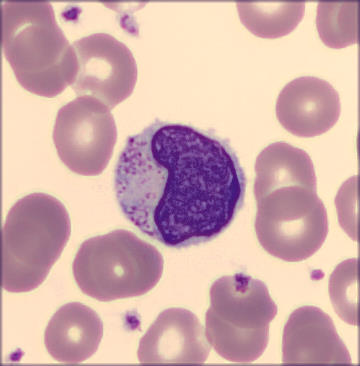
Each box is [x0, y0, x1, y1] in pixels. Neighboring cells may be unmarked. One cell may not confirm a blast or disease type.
Blood smear, cell morphology.
Large granular lymphocyte: [111, 118, 246, 248]